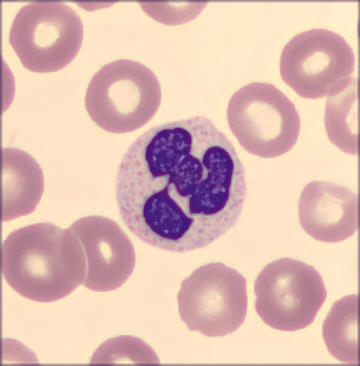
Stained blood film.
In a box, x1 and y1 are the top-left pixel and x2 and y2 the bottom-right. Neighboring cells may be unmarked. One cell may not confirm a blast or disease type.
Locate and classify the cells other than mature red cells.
Neutrophil: x1=113 y1=115 x2=248 y2=255